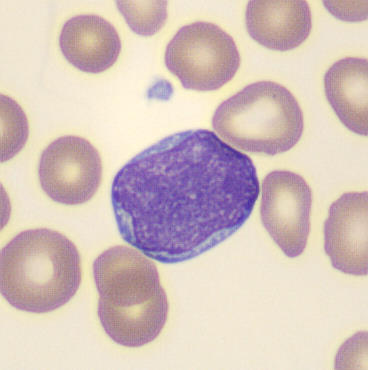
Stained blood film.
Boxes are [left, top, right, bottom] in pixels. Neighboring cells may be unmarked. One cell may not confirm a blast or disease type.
Undifferentiated blast: [106, 124, 261, 266]